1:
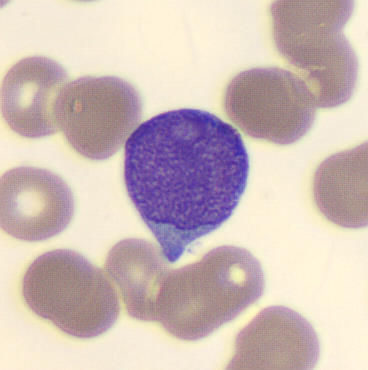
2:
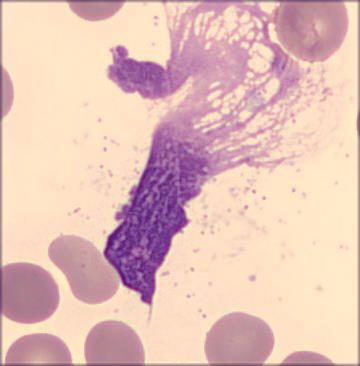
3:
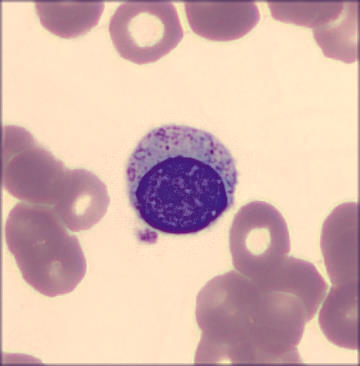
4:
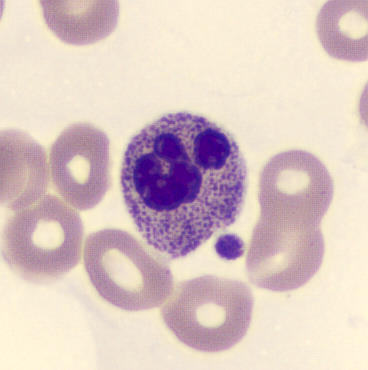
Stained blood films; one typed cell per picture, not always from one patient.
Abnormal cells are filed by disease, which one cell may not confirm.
1: myeloblast
2: lysed cell
3: large granular lymphocyte
4: neutrophil